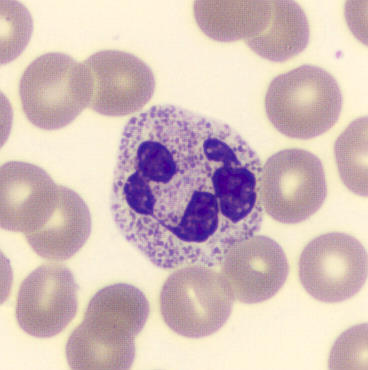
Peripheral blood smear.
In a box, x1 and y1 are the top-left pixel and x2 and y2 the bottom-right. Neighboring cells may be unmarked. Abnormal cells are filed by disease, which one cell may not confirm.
Neutrophil: x1=108 y1=102 x2=265 y2=273